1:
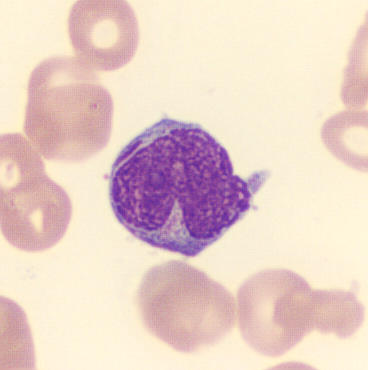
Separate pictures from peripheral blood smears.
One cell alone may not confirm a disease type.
Acute promyelocytic leukemia (AML-M3) cell.
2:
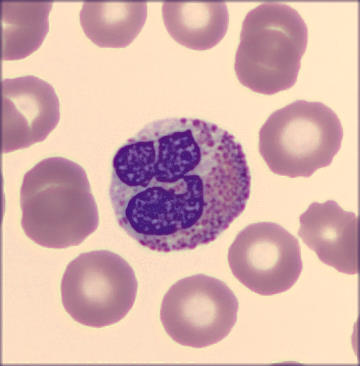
Eosinophil.
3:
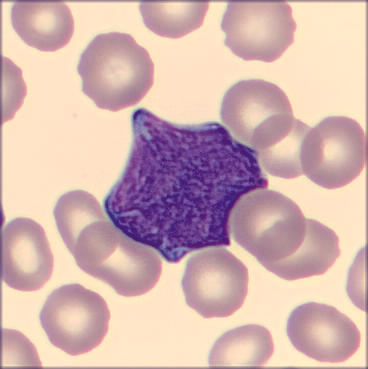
Lymphoblast.
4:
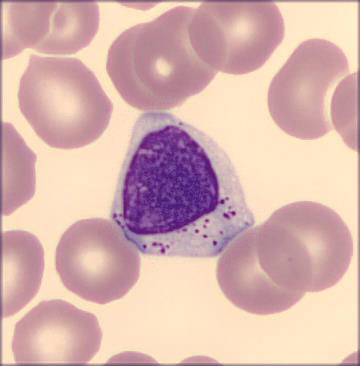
Large granular lymphocyte.